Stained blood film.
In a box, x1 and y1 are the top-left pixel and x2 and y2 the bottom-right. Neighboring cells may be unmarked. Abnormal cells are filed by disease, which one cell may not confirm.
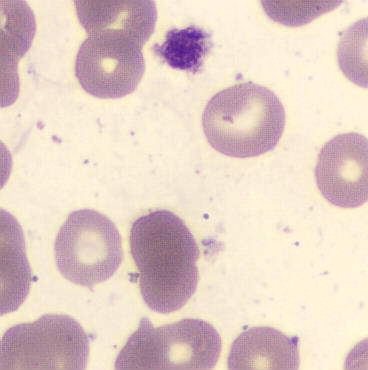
x1=151 y1=15 x2=224 y2=70: giant platelet